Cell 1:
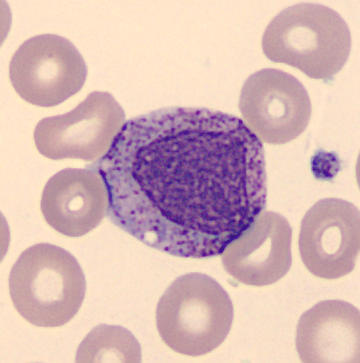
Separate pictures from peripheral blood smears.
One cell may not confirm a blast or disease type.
Promyelocyte.
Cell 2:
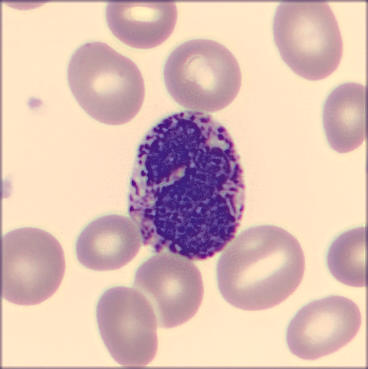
Basophil.